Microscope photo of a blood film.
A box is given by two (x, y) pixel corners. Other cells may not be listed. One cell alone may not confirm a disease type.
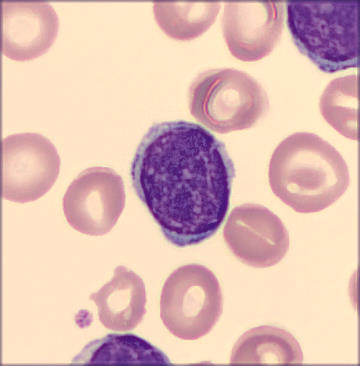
Chronic lymphocytic leukemia cell: (129, 118)-(235, 248)